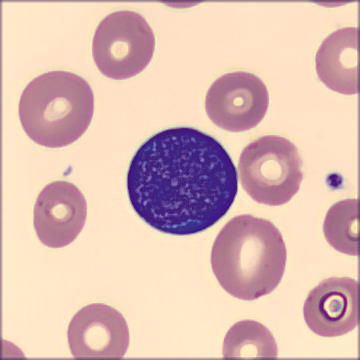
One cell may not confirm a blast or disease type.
Peripheral blood smear.
Cell type: lymphoblast.